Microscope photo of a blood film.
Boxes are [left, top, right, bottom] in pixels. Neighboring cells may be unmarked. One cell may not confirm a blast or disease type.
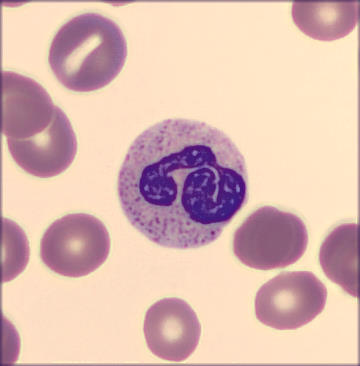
Neutrophil: [116, 116, 249, 251]